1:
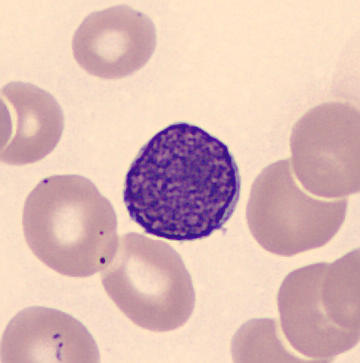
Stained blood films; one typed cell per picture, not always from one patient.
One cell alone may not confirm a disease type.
Mantle cell lymphoma cell.
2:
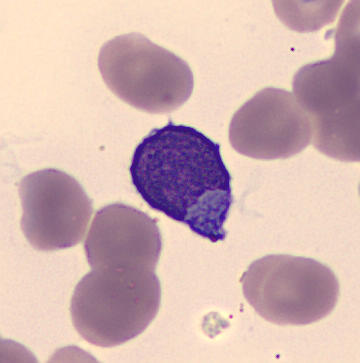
Acute promyelocytic leukemia (AML-M3) cell.